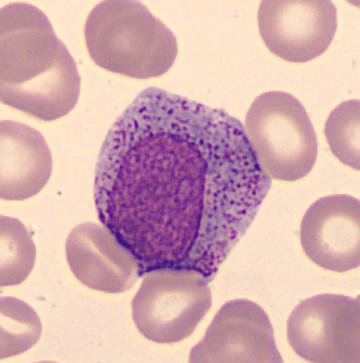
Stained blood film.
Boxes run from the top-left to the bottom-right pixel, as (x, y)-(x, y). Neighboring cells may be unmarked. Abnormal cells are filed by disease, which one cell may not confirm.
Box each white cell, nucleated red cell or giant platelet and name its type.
Promyelocyte: (91, 84)-(266, 289)